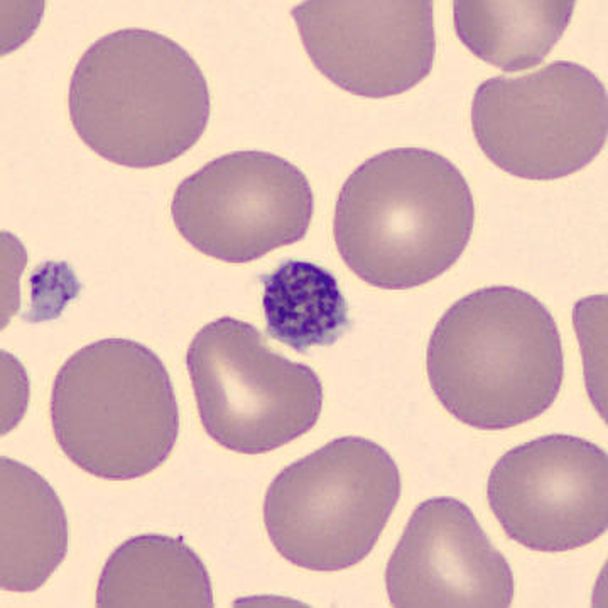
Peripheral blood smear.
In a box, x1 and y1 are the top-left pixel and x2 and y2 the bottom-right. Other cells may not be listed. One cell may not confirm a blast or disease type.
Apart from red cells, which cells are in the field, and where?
Giant platelet: x1=257 y1=248 x2=353 y2=348